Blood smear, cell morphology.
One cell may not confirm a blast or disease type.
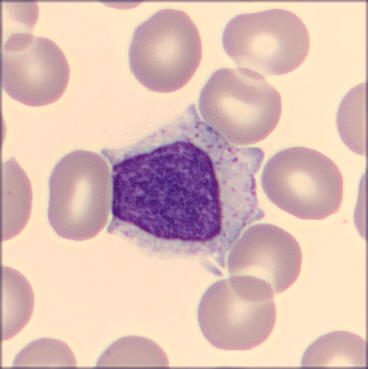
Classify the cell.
Large granular lymphocyte.